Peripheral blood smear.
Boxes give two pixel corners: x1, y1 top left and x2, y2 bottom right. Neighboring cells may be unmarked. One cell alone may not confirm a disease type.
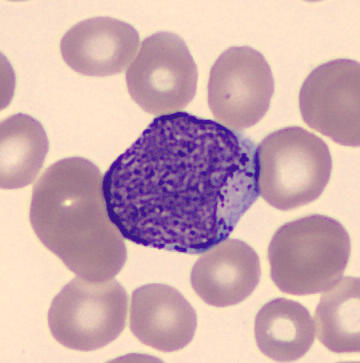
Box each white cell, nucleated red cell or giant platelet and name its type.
Myelocyte: x1=101 y1=109 x2=260 y2=256